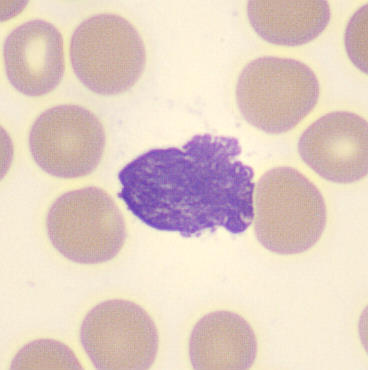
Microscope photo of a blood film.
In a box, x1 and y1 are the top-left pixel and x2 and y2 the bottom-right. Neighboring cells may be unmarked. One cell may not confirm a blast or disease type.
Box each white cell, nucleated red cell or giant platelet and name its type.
Lysed cell: x1=115 y1=130 x2=257 y2=241